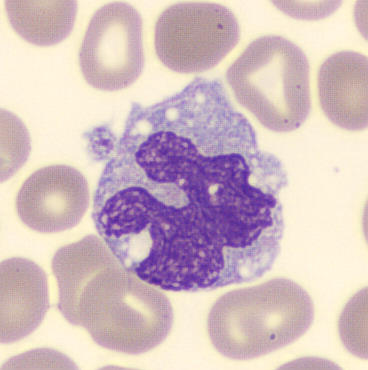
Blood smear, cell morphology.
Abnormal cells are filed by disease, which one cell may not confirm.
This is a monocyte.